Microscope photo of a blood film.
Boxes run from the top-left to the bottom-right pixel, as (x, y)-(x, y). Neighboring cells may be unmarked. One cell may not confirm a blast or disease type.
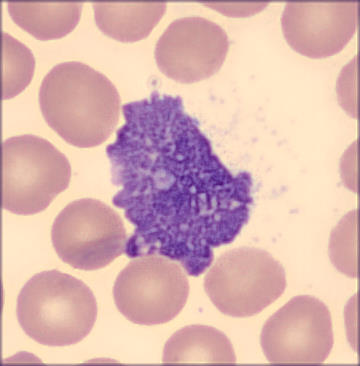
(104, 94)-(253, 276): lysed cell